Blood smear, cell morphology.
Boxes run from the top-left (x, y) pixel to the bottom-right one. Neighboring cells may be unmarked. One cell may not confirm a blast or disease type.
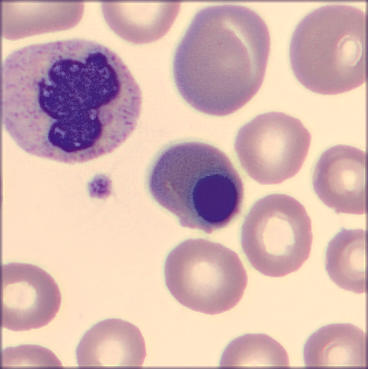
(0, 37) to (140, 166): neutrophil
(146, 139) to (242, 231): erythroblast